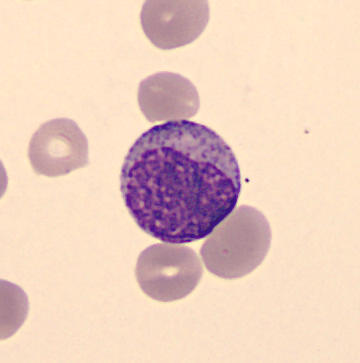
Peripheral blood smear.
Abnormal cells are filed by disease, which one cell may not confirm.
Myelocyte.